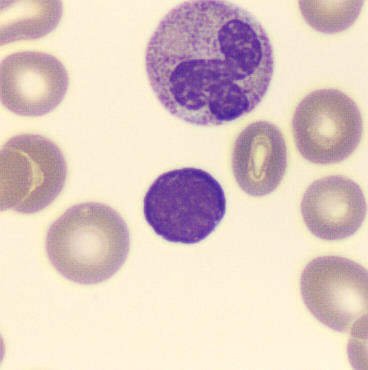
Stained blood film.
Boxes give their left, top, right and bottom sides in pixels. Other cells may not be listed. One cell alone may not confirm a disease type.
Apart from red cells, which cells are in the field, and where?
Neutrophil: left=132, top=0, right=289, bottom=119
Follicular lymphoma cell: left=141, top=163, right=227, bottom=246